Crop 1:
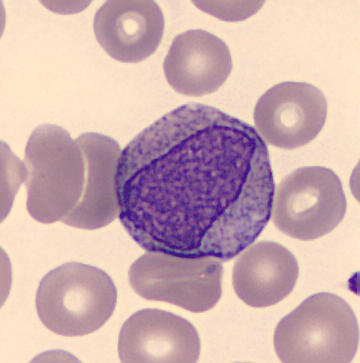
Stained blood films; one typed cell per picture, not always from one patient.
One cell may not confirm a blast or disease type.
Myelocyte.
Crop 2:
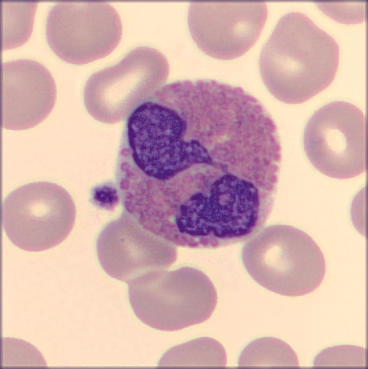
Eosinophil.